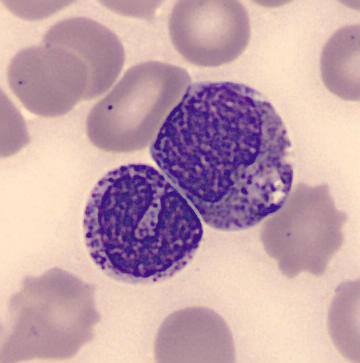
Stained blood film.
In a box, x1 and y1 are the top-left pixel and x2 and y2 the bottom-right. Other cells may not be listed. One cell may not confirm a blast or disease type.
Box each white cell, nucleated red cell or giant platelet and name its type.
Neutrophil: x1=81 y1=160 x2=202 y2=285
Myelocyte: x1=152 y1=78 x2=292 y2=231